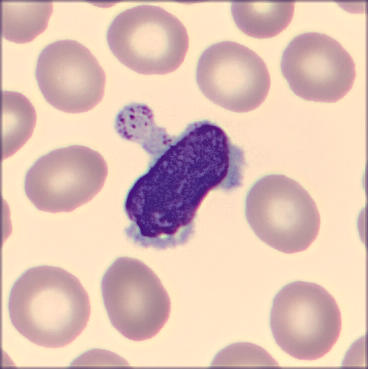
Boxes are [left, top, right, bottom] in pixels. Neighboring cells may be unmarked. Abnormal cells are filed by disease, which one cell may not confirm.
Microscope photo of a blood film.
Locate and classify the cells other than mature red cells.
Large granular lymphocyte: [121, 119, 245, 251]